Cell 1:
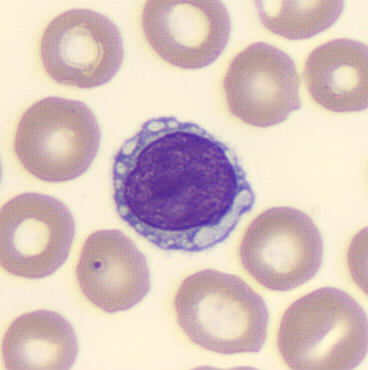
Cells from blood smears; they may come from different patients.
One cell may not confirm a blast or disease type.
Marginal zone lymphoma cell.
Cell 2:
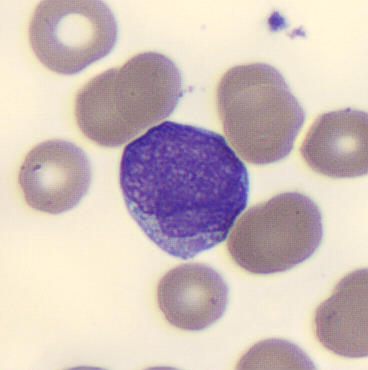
Myeloblast.
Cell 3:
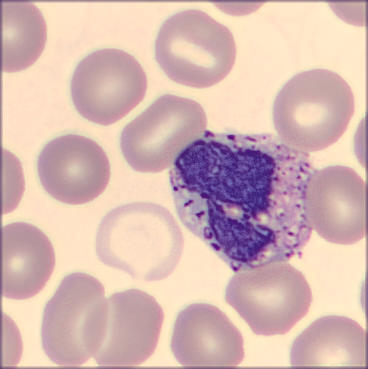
Basophil.